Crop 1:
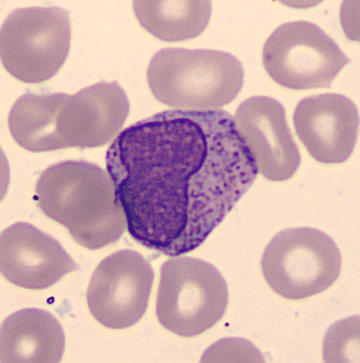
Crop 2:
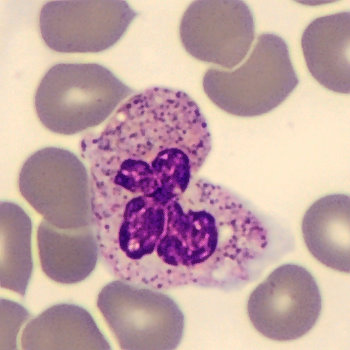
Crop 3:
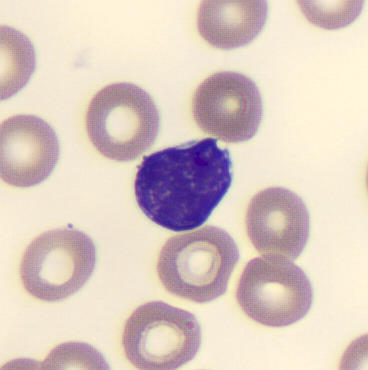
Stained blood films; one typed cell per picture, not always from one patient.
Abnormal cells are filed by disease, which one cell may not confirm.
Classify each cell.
Crop 1: metamyelocyte
Crop 2: neutrophil
Crop 3: lymphoblast